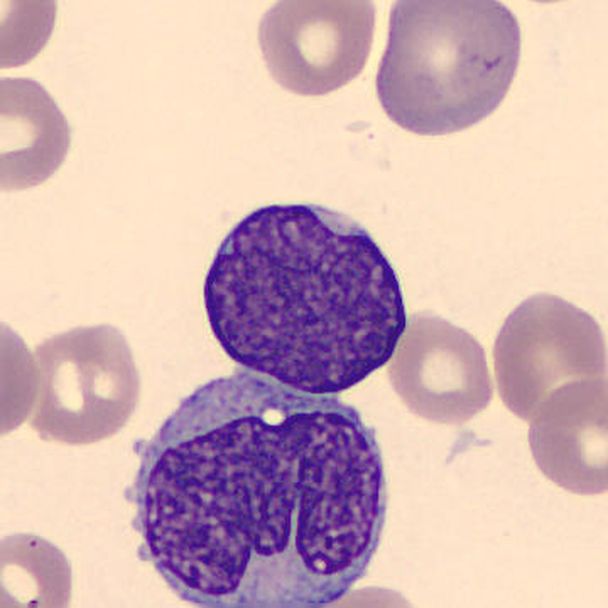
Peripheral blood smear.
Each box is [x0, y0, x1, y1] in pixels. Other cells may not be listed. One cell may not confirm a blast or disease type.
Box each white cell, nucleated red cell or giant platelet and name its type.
Monoblast: [127, 370, 393, 608]
Undifferentiated blast: [188, 192, 412, 364]